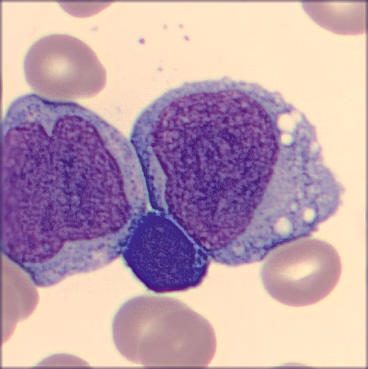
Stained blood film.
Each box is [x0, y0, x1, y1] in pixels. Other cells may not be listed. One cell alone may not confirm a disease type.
3 cells are marked: monoblast (2) and lymphocyte (1).
Monoblast: [0, 89, 130, 285]
Lymphocyte: [124, 225, 199, 305]
Monoblast: [127, 76, 338, 268]